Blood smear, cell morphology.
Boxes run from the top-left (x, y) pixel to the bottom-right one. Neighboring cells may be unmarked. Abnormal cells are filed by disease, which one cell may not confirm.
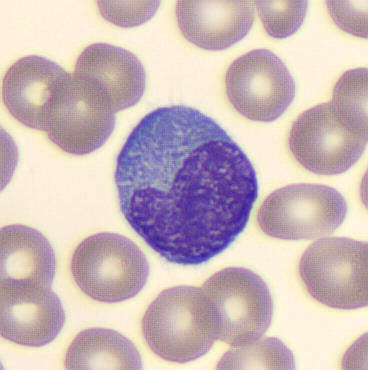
(111, 103) to (261, 268): hyperbasophilic/activated lymphocyte